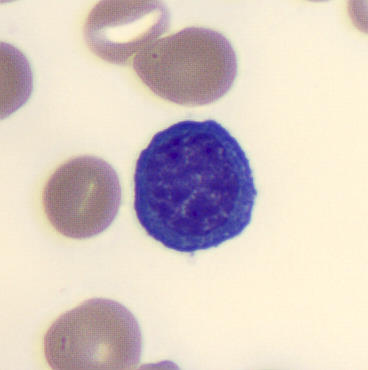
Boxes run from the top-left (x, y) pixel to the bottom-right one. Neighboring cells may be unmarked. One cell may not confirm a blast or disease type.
Blood smear, cell morphology.
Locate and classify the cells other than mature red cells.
Erythroblast: (127, 114) to (264, 259)